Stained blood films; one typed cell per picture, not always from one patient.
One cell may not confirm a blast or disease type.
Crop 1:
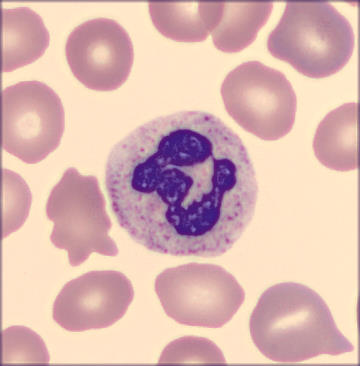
Neutrophil.
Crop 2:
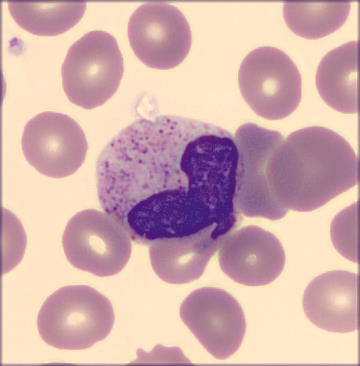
Metamyelocyte.
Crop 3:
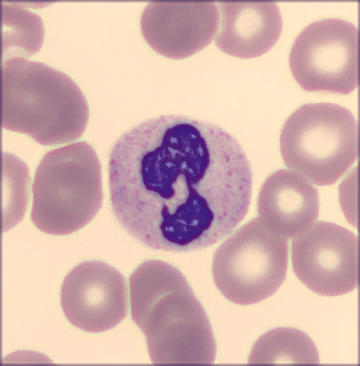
Neutrophil.
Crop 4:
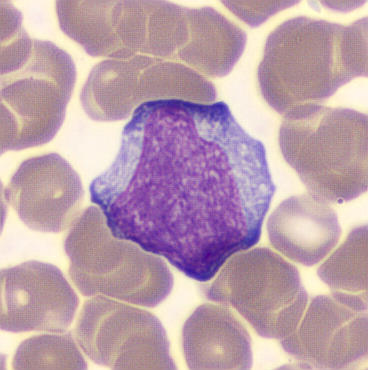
Hyperbasophilic/activated lymphocyte.
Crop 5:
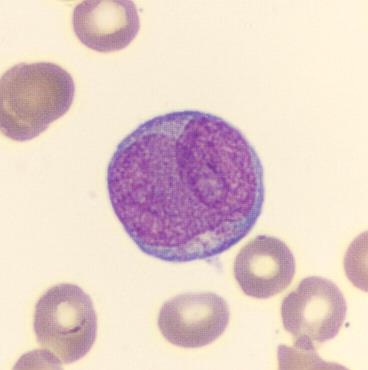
Acute promyelocytic leukemia (AML-M3) cell.
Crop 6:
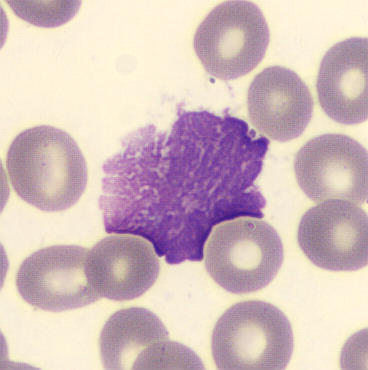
Lysed cell.